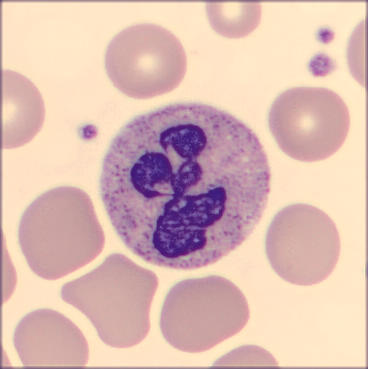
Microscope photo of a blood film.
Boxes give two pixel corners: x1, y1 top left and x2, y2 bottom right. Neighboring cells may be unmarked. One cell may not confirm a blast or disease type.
x1=96 y1=99 x2=272 y2=272: neutrophil